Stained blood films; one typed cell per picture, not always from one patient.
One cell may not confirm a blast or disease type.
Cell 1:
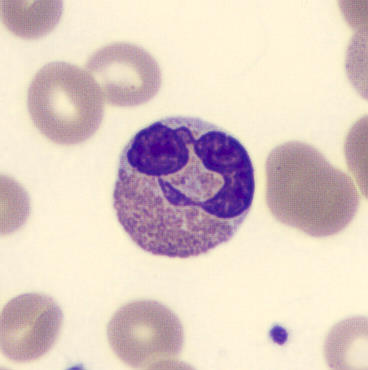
Eosinophil.
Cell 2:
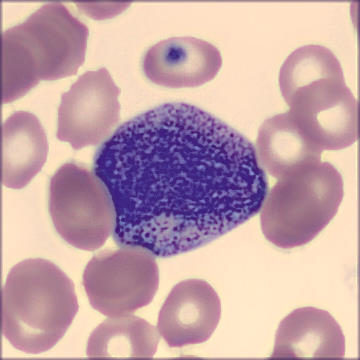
Promyelocyte.
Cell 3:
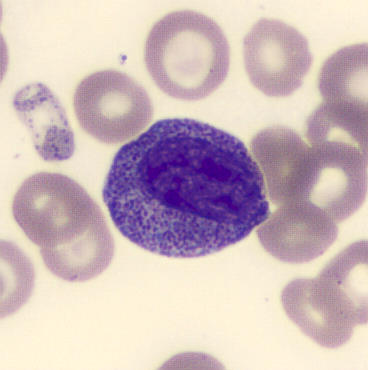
Promyelocyte.
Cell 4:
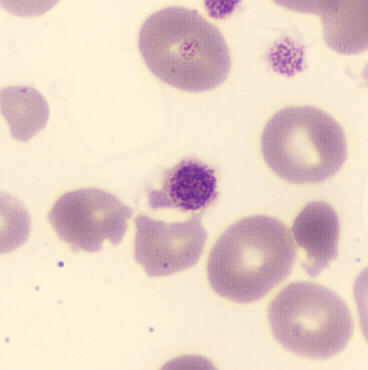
Giant platelet.
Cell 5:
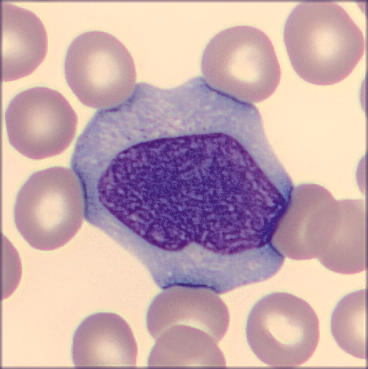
Hyperbasophilic/activated lymphocyte.
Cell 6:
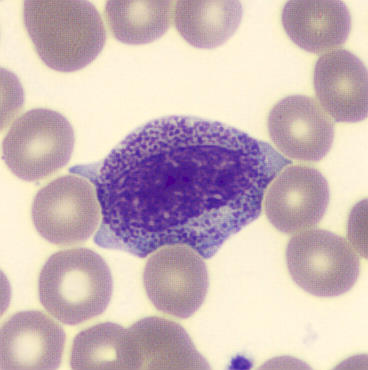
Myelocyte.
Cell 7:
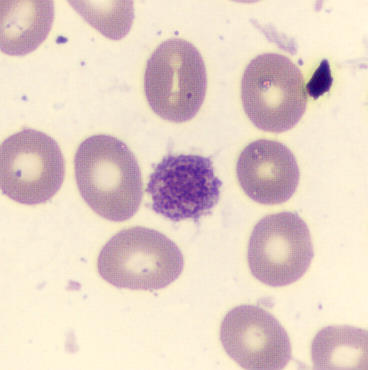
Giant platelet.
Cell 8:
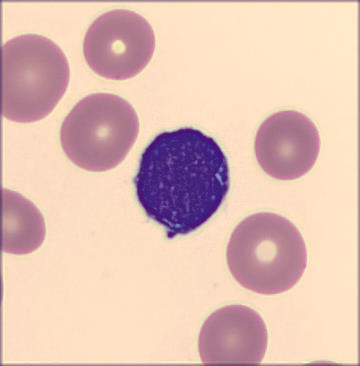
Lymphoblast.